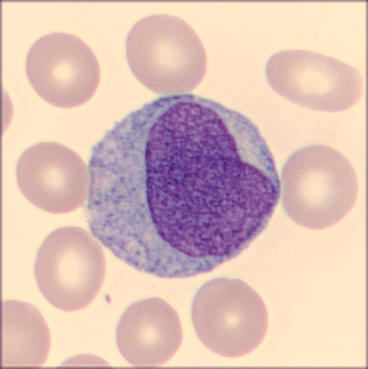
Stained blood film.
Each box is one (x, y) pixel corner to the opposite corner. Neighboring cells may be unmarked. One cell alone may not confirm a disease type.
Monoblast: (84, 88) to (277, 281)